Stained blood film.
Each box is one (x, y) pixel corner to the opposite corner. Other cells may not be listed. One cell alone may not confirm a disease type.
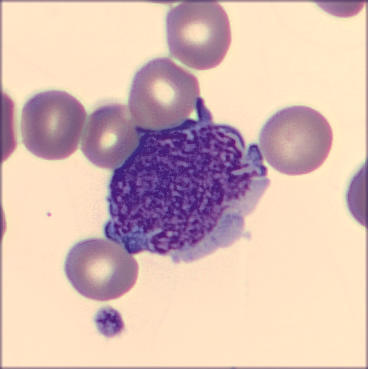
Lymphoblast: (100, 100) to (269, 265)